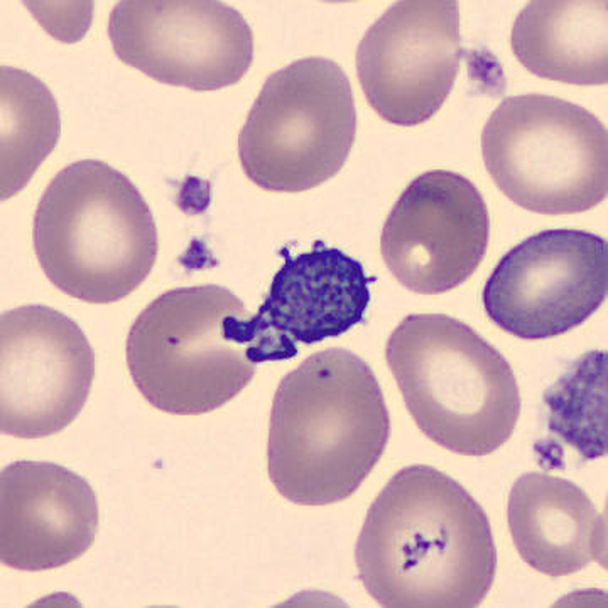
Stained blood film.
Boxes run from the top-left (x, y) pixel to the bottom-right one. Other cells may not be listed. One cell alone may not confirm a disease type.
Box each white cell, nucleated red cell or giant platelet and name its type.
Giant platelet: (236, 236) to (372, 362)
Giant platelet: (529, 344) to (608, 483)